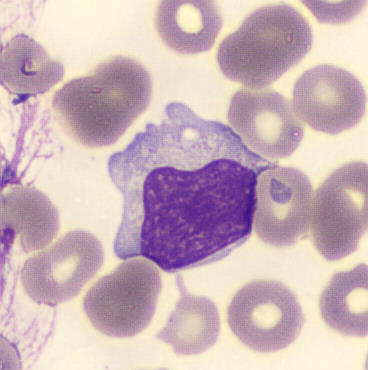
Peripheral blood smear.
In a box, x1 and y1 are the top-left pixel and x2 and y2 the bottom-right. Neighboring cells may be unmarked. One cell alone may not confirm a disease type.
Hyperbasophilic/activated lymphocyte: x1=108 y1=103 x2=264 y2=275